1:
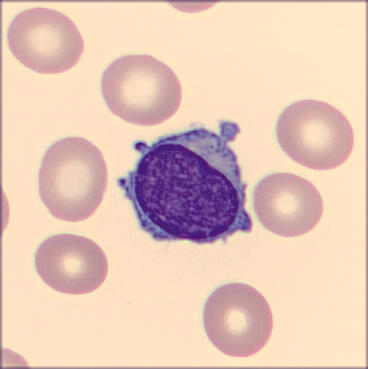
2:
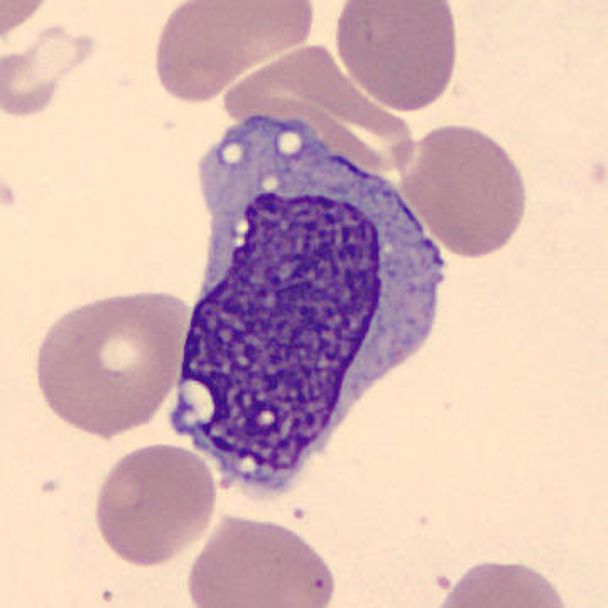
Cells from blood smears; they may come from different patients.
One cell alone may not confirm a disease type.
1: lymphocyte
2: monoblast